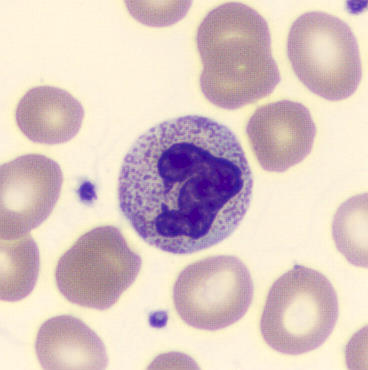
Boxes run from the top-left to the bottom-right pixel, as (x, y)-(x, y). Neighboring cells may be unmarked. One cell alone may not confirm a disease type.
Peripheral blood smear.
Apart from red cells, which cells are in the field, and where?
Neutrophil: (115, 110)-(256, 258)